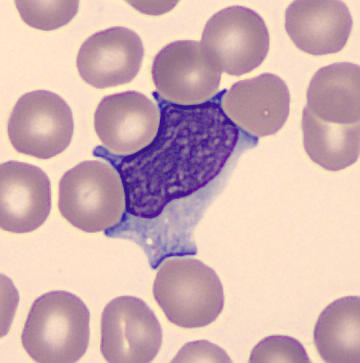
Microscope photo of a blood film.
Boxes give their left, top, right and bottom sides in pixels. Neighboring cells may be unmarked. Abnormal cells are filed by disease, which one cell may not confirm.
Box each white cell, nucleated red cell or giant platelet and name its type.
Hyperbasophilic/activated lymphocyte: left=99, top=92, right=251, bottom=272